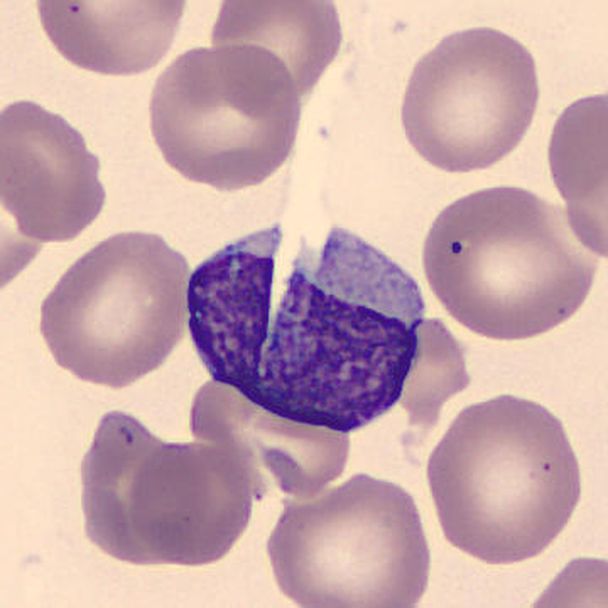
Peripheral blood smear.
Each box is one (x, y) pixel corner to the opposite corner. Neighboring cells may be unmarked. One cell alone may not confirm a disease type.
Myeloblast: (190, 222) to (435, 477)